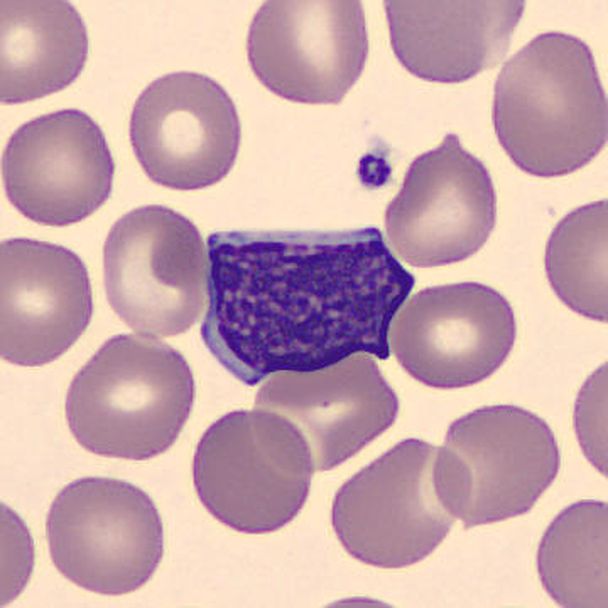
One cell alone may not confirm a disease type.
Blood smear, cell morphology.
Chronic lymphocytic leukemia cell.